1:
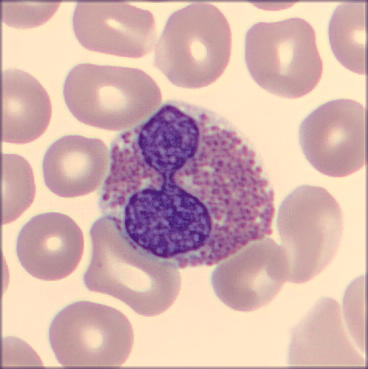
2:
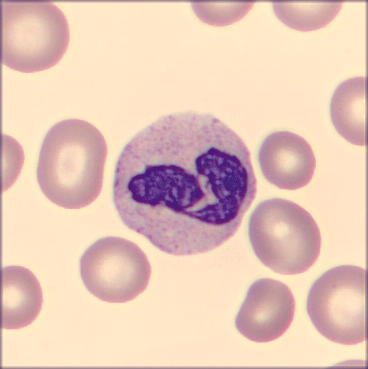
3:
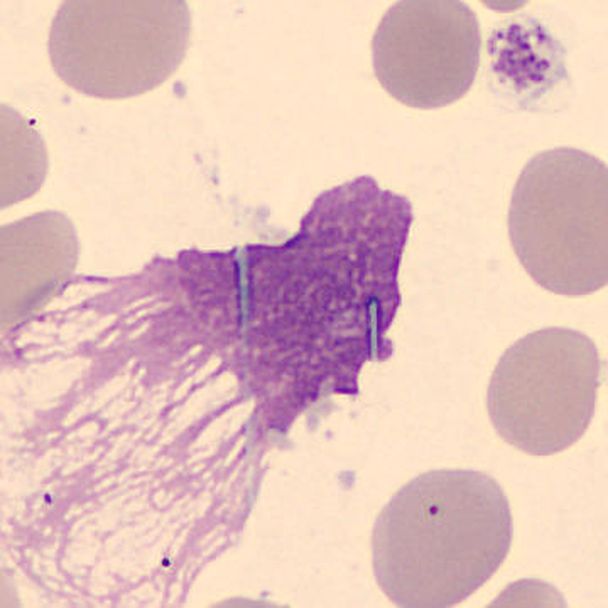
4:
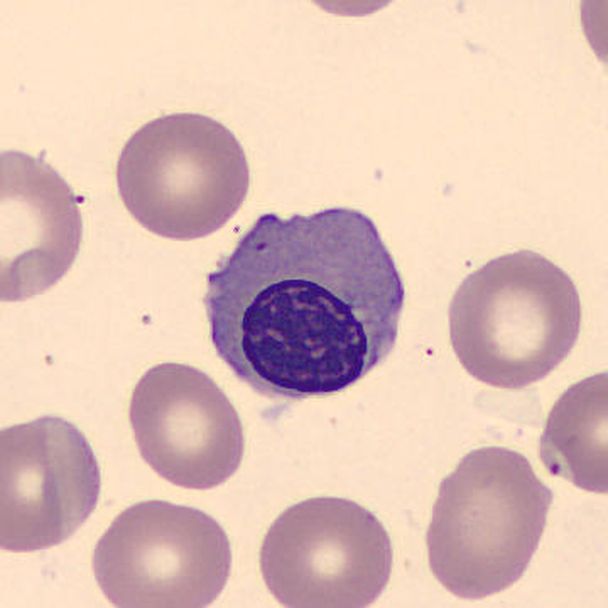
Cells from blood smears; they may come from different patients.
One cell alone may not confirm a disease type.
1: eosinophil
2: neutrophil
3: lysed cell
4: erythroblast